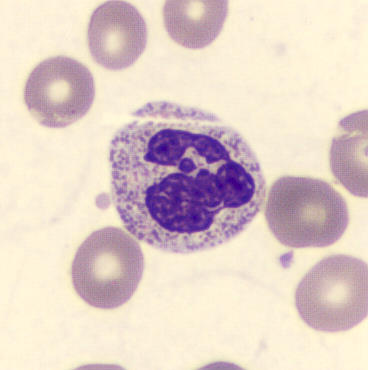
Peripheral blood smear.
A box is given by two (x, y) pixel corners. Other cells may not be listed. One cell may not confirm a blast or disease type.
Neutrophil: (106, 97)-(267, 256)